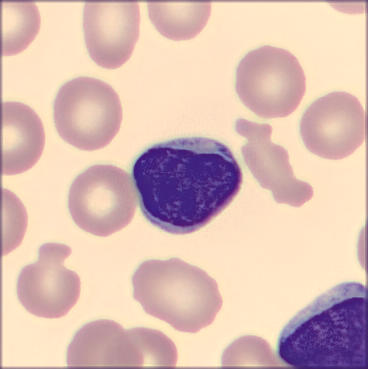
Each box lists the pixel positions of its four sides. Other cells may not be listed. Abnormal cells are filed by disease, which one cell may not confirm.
Microscope photo of a blood film.
left=129, top=132, right=242, bottom=235: chronic lymphocytic leukemia cell